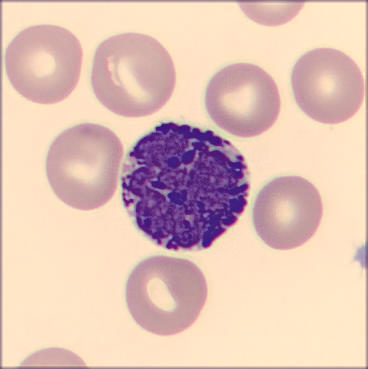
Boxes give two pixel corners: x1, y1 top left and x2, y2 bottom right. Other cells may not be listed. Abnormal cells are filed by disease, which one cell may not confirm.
Peripheral blood smear.
Basophil: x1=119 y1=119 x2=252 y2=252